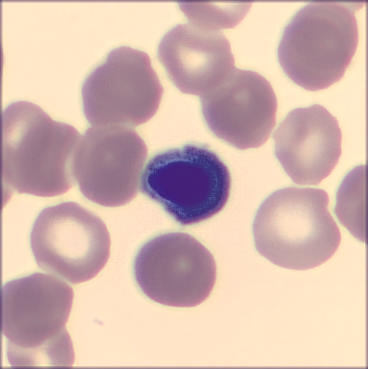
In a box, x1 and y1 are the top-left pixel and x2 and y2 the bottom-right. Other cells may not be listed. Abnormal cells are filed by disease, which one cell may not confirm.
Microscope photo of a blood film.
x1=140 y1=141 x2=230 y2=224: erythroblast